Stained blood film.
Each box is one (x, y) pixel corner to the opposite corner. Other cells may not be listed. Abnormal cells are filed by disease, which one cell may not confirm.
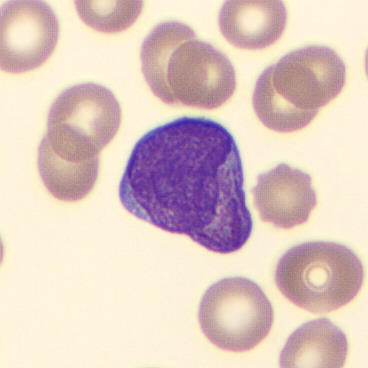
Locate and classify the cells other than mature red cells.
Acute promyelocytic leukemia (AML-M3) cell: (116, 110) to (257, 256)